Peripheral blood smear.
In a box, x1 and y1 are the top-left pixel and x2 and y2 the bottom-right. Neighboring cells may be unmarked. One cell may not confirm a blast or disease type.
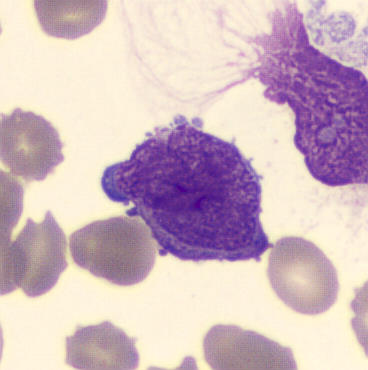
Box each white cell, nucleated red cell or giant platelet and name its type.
Acute promyelocytic leukemia (AML-M3) cell: x1=100 y1=114 x2=272 y2=267
Lysed cell: x1=226 y1=10 x2=368 y2=191